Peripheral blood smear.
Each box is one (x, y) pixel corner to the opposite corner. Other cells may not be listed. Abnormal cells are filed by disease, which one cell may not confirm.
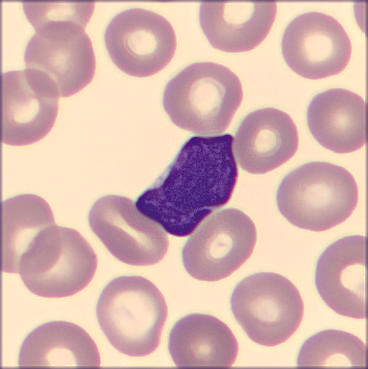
Follicular lymphoma cell: (135, 131) to (239, 237)